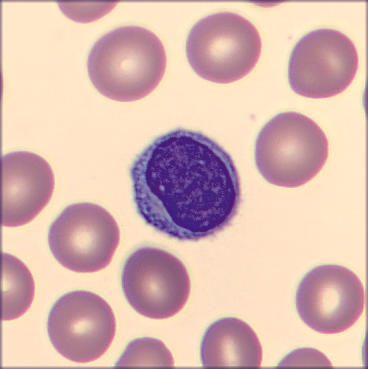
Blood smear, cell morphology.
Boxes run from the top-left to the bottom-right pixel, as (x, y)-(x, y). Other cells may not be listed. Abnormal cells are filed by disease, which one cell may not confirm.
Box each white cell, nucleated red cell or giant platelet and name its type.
Lymphocyte: (128, 127)-(242, 241)